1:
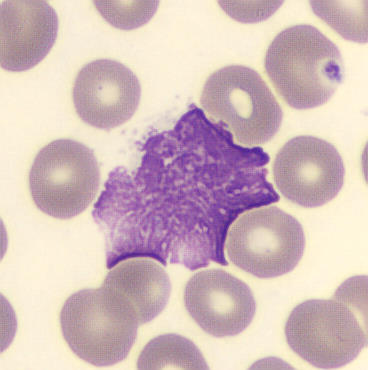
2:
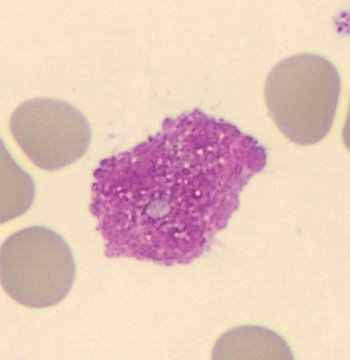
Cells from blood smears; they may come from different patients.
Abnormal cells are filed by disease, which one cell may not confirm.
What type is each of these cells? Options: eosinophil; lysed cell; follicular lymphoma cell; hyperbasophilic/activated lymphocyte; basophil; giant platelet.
1: lysed cell
2: lysed cell